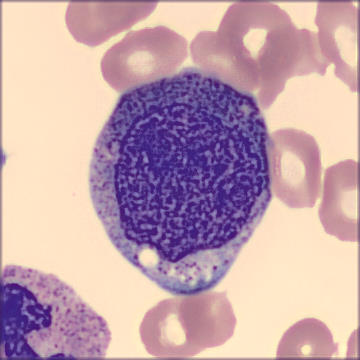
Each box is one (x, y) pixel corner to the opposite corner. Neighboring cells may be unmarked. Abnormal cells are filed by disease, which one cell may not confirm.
Peripheral blood smear.
Promyelocyte: (87, 59) to (278, 298)